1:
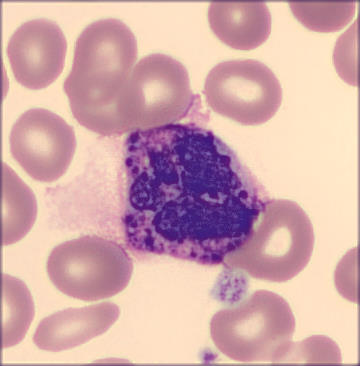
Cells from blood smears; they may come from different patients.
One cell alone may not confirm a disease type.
Basophil.
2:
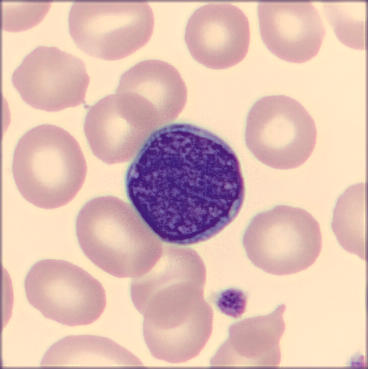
Sézary cell.
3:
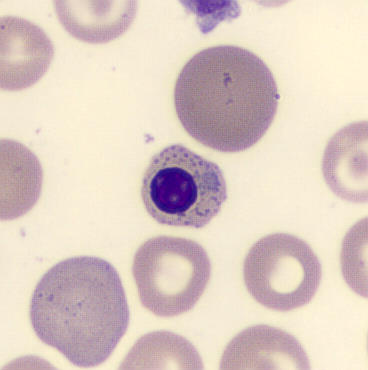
Erythroblast.
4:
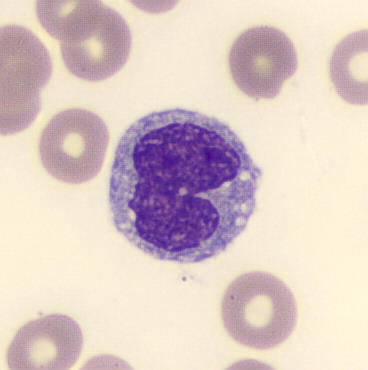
Monocyte.
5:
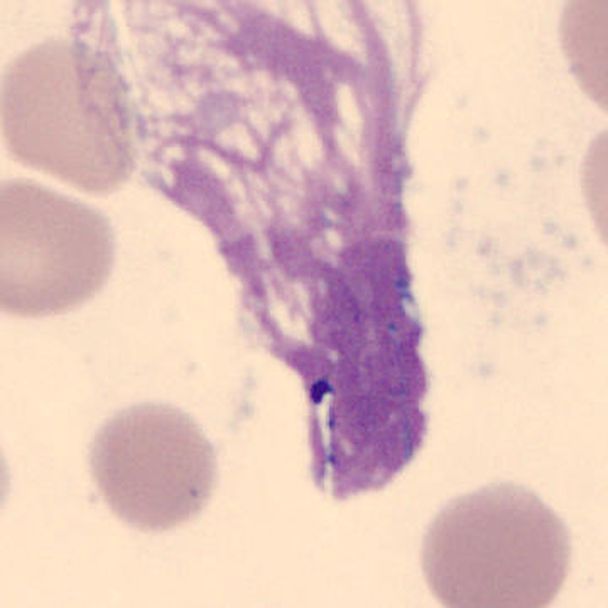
Lysed cell.
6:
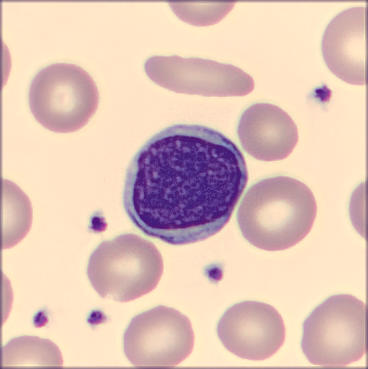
Chronic lymphocytic leukemia cell.